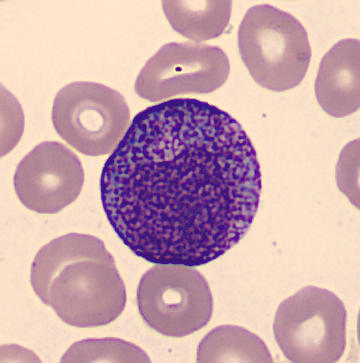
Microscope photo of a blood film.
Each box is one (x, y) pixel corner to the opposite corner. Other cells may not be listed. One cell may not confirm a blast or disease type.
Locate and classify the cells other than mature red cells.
Promyelocyte: (97, 97) to (264, 268)